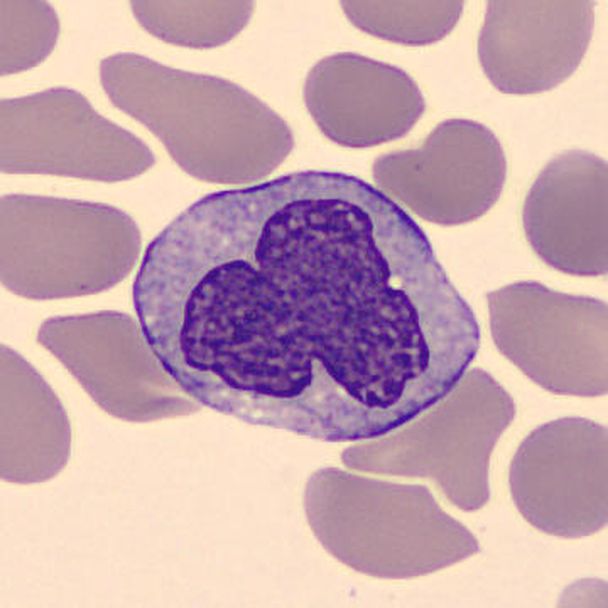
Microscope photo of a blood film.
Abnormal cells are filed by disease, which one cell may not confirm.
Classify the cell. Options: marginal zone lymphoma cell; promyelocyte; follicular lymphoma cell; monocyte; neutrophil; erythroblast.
This is a monocyte.